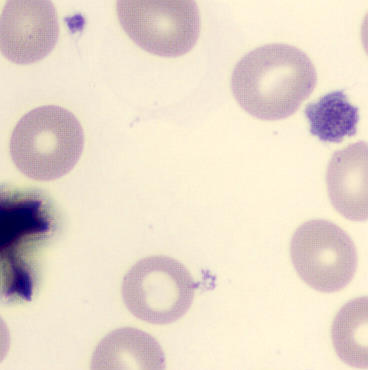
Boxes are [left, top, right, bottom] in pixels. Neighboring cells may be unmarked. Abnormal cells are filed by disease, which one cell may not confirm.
Stained blood film.
[300, 51, 357, 173]: giant platelet